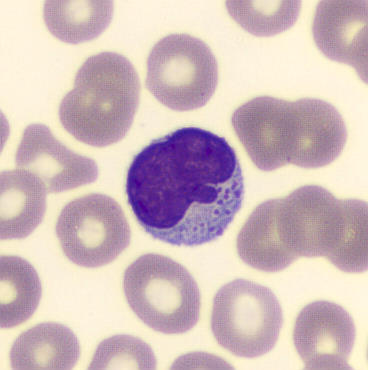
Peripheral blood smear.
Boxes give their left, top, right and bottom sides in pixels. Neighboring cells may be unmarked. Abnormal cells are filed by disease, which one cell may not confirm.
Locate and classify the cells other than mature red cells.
Large granular lymphocyte: left=124, top=123, right=247, bottom=250